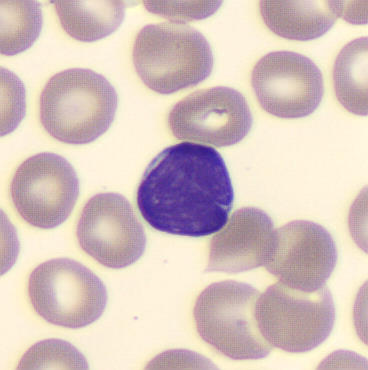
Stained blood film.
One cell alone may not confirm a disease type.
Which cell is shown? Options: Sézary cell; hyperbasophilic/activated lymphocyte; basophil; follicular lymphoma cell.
This is a follicular lymphoma cell.